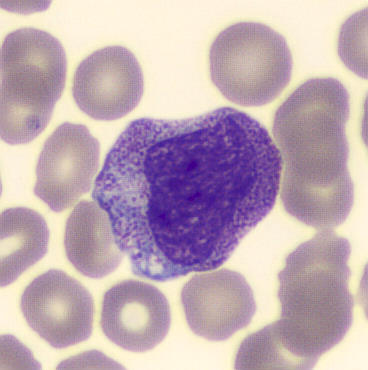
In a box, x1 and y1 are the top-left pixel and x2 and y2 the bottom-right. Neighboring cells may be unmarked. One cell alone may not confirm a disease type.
Microscope photo of a blood film.
Promyelocyte: x1=91 y1=104 x2=285 y2=282